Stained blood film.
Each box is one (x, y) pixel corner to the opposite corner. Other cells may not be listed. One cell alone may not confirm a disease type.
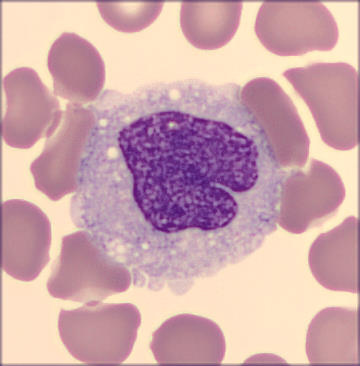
Monocyte: (72, 76) to (281, 288)